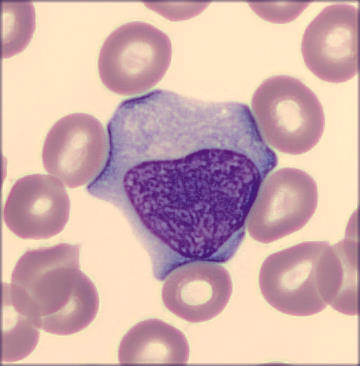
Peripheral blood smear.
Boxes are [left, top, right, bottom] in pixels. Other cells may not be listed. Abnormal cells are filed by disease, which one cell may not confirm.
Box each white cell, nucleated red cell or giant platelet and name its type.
Hyperbasophilic/activated lymphocyte: [89, 89, 276, 278]